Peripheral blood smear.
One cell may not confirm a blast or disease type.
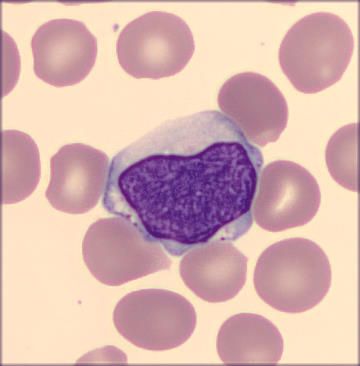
Cell type: hyperbasophilic/activated lymphocyte.